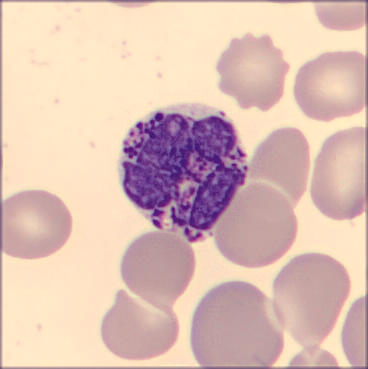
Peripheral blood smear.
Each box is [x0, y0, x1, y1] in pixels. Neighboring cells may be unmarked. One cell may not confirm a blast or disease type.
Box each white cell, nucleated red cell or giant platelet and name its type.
Basophil: [115, 100, 248, 243]